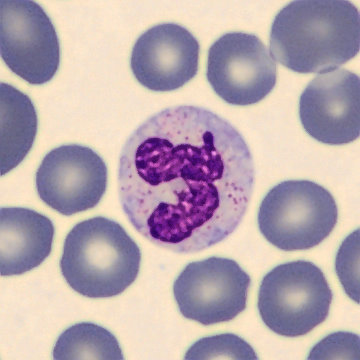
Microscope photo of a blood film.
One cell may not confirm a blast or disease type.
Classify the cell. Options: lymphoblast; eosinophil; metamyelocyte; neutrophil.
Neutrophil.